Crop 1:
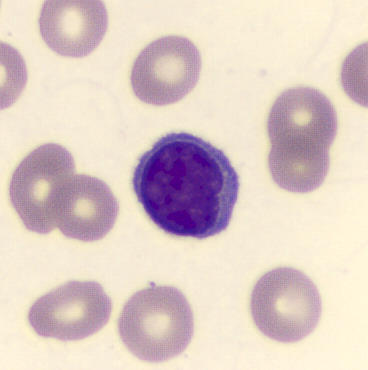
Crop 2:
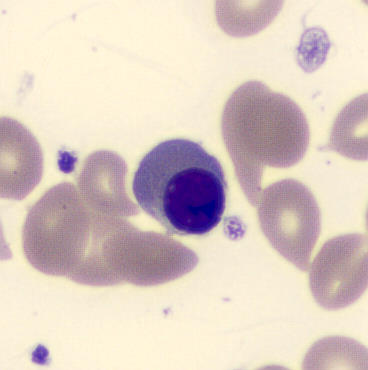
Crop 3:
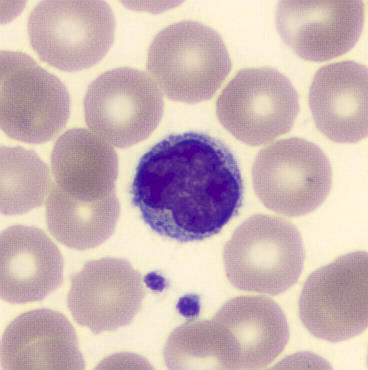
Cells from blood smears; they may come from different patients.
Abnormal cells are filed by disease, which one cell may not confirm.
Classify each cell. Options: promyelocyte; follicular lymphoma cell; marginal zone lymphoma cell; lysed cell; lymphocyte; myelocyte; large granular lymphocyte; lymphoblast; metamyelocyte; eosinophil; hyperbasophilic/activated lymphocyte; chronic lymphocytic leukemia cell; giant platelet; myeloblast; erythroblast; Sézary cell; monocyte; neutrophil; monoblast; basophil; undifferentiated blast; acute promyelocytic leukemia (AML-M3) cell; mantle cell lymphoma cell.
Crop 1: lymphocyte
Crop 2: erythroblast
Crop 3: lymphocyte